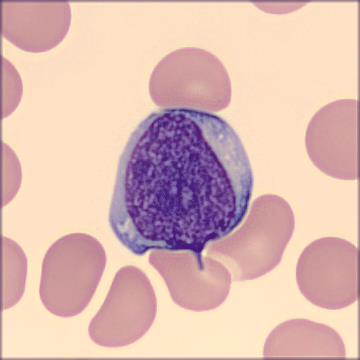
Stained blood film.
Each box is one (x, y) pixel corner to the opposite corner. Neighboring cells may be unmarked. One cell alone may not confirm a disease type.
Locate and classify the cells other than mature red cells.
Undifferentiated blast: (109, 106) to (254, 255)